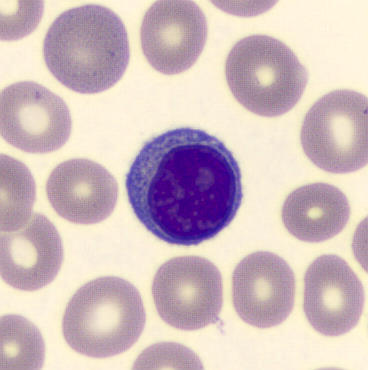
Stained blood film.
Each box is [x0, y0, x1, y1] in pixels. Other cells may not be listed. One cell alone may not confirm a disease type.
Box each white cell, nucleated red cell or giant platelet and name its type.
Lymphocyte: [123, 124, 246, 247]